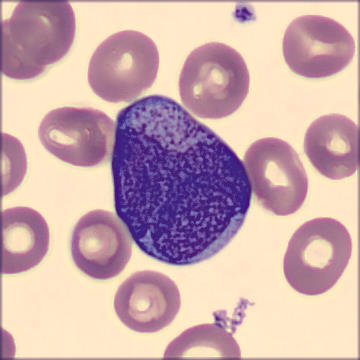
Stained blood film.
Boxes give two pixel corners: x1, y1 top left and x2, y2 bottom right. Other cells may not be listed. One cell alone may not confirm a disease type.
x1=108 y1=96 x2=253 y2=268: acute promyelocytic leukemia (AML-M3) cell